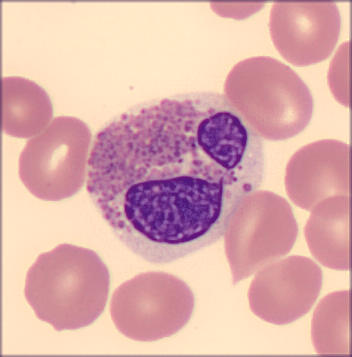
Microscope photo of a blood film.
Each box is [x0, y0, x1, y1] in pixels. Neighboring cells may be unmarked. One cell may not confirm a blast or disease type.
Eosinophil: [86, 87, 263, 267]